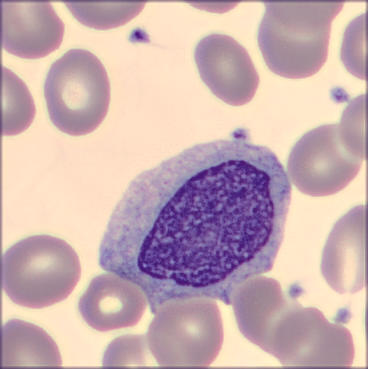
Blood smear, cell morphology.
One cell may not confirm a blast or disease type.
Monocyte.